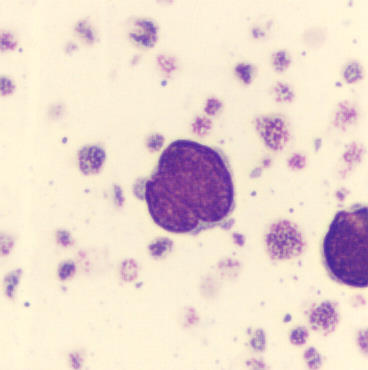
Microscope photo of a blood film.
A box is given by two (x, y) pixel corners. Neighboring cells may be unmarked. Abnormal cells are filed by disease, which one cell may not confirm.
Sézary cell: (144, 137)-(235, 236)